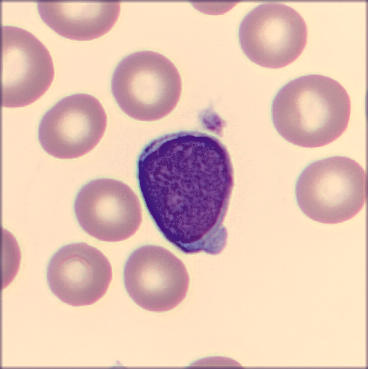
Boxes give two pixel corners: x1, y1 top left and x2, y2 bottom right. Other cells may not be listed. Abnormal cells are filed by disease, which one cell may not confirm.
Stained blood film.
x1=133 y1=127 x2=234 y2=256: lymphoblast